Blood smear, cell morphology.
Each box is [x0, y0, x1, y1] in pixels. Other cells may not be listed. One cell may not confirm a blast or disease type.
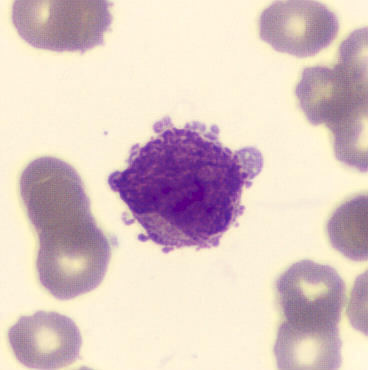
Acute promyelocytic leukemia (AML-M3) cell: [107, 116, 246, 254]